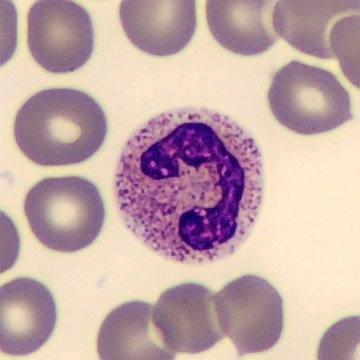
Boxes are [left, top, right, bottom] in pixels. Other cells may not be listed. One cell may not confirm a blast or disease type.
Blood smear, cell morphology.
Neutrophil: [111, 103, 269, 266]